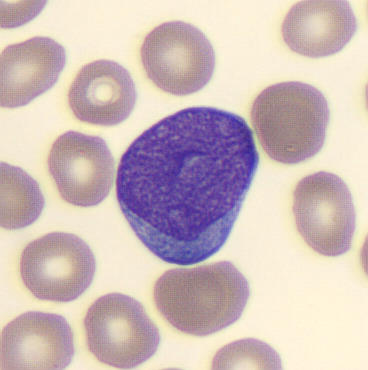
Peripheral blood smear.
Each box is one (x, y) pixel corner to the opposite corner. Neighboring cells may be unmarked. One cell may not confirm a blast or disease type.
Myeloblast: (113, 103) to (262, 269)